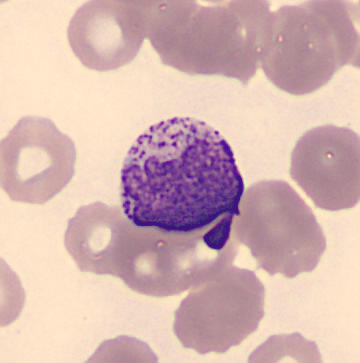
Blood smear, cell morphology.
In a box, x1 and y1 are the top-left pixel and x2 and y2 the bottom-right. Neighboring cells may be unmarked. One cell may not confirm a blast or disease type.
Myelocyte: x1=115 y1=111 x2=245 y2=286